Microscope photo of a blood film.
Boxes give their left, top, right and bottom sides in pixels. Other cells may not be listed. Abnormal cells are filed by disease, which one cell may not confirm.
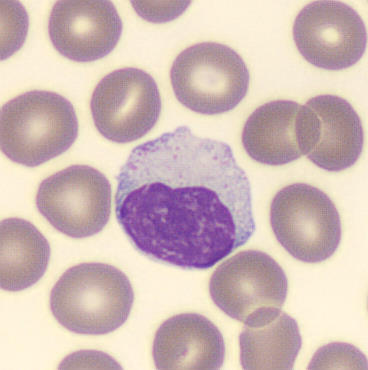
Large granular lymphocyte: left=112, top=124, right=257, bottom=272